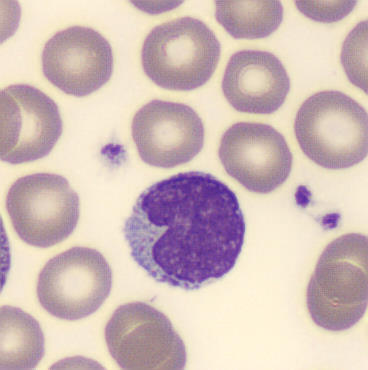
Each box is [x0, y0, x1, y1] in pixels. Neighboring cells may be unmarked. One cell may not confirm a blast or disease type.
Peripheral blood smear.
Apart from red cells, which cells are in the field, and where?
Large granular lymphocyte: [122, 168, 248, 293]